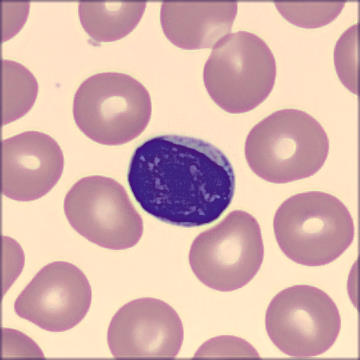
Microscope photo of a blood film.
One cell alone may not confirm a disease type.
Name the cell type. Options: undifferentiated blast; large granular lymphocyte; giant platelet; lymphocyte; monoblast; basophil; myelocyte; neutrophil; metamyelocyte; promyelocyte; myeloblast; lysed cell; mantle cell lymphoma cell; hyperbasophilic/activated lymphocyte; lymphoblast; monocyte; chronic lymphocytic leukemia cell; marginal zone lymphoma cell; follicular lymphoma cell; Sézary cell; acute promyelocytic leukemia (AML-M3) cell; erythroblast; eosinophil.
The cell is a chronic lymphocytic leukemia cell.